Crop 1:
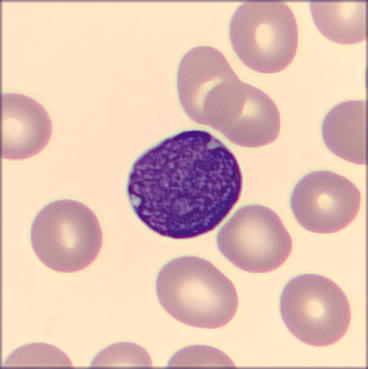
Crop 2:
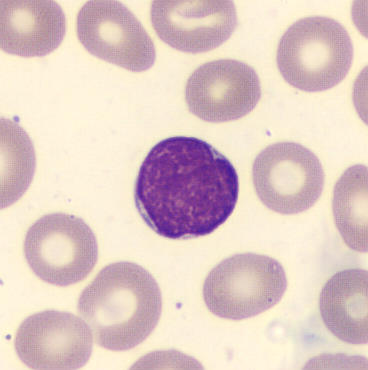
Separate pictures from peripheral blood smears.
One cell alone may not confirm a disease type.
Crop 1: lymphoblast
Crop 2: mantle cell lymphoma cell